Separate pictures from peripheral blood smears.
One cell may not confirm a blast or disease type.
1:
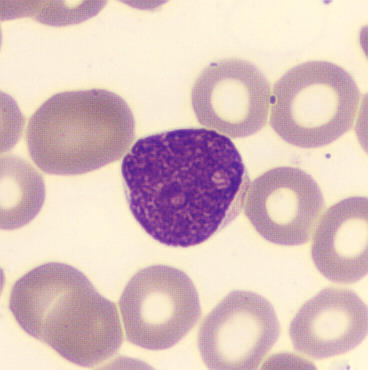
Myeloblast.
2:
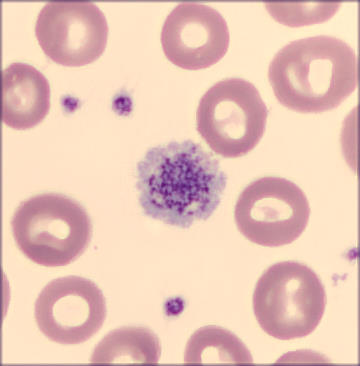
Giant platelet.
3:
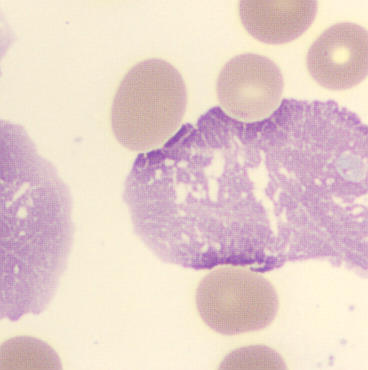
Lysed cell.
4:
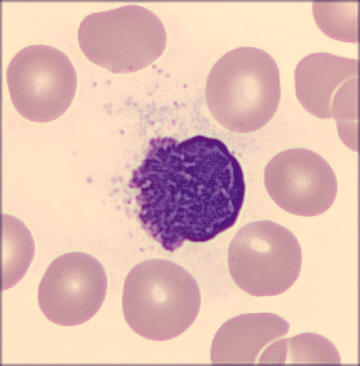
Lysed cell.
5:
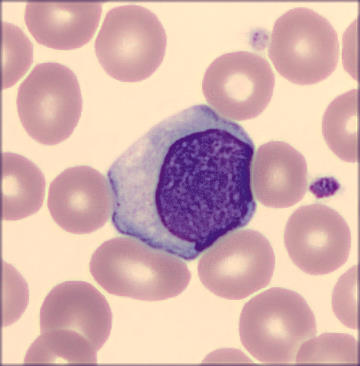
Hyperbasophilic/activated lymphocyte.
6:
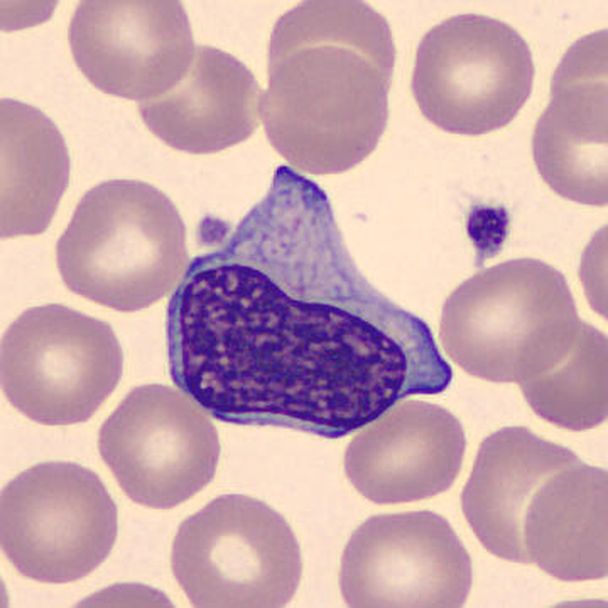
Marginal zone lymphoma cell.
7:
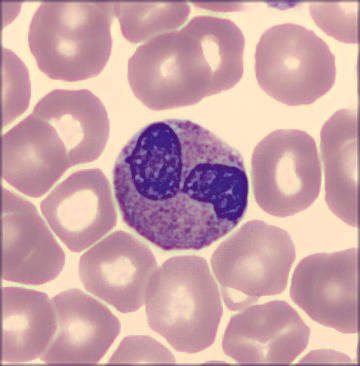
Eosinophil.
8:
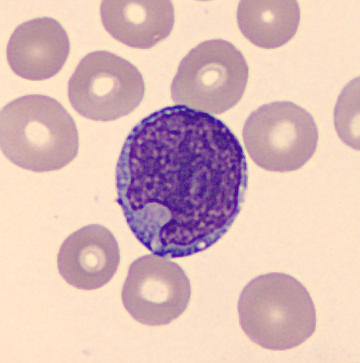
Lymphoblast.